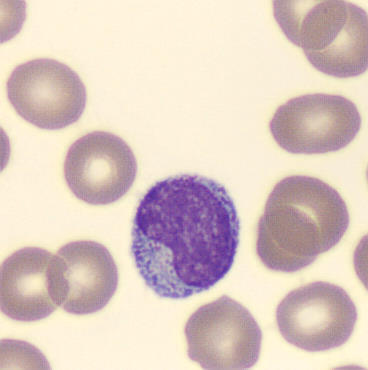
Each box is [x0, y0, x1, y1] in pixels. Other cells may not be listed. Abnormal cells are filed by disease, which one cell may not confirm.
Blood smear, cell morphology.
Large granular lymphocyte: [129, 170, 244, 302]